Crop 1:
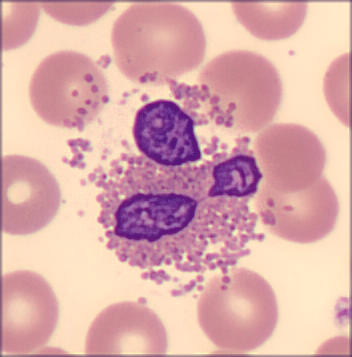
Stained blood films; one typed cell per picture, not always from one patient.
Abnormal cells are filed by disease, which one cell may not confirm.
Eosinophil.
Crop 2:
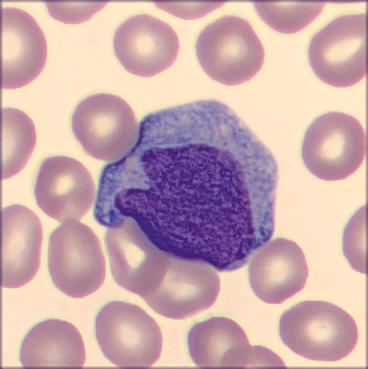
Monoblast.